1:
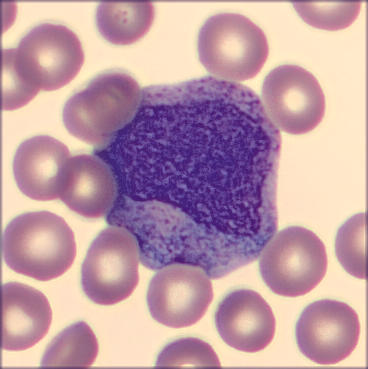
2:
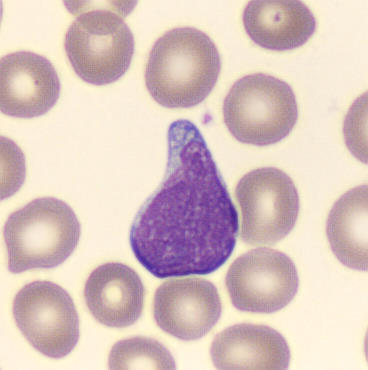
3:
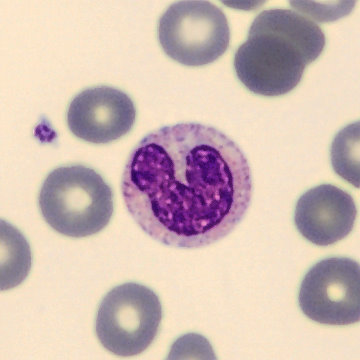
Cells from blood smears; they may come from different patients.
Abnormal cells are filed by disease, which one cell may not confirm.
1: promyelocyte
2: lymphoblast
3: neutrophil